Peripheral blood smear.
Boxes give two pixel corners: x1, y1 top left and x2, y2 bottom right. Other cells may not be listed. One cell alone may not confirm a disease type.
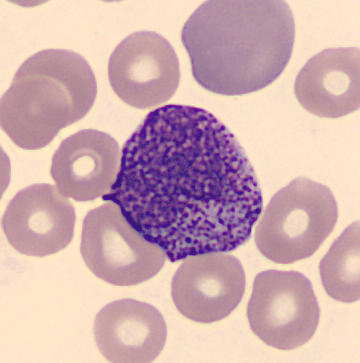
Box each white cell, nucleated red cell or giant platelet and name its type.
Promyelocyte: x1=107 y1=102 x2=262 y2=262